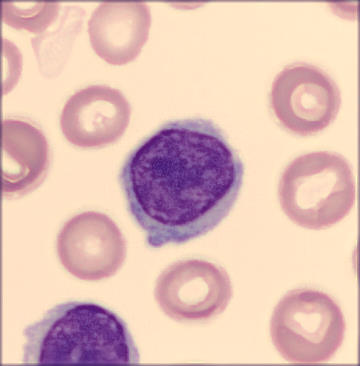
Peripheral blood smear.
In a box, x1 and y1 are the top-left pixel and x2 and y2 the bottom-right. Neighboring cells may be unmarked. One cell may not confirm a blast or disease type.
Chronic lymphocytic leukemia cell: x1=9 y1=301 x2=187 y2=366
Chronic lymphocytic leukemia cell: x1=118 y1=116 x2=245 y2=247